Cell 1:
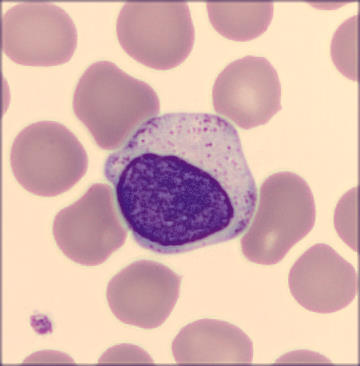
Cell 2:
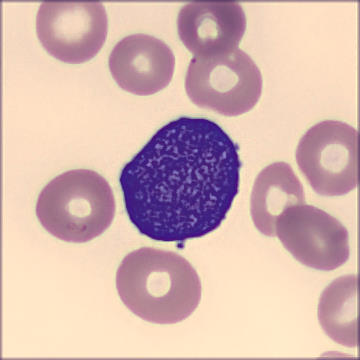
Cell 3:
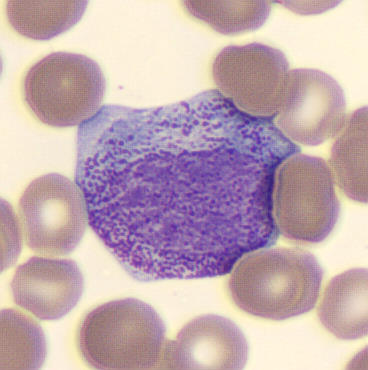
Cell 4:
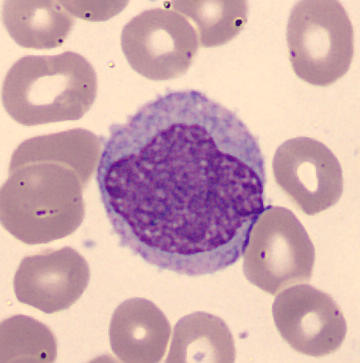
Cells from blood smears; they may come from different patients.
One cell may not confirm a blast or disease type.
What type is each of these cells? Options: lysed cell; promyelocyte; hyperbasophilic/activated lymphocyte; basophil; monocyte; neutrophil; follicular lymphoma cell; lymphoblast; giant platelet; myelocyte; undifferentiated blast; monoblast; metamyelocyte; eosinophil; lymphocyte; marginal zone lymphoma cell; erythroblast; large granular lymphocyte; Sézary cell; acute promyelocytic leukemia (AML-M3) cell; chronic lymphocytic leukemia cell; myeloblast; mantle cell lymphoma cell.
Cell 1: large granular lymphocyte
Cell 2: undifferentiated blast
Cell 3: promyelocyte
Cell 4: monoblast